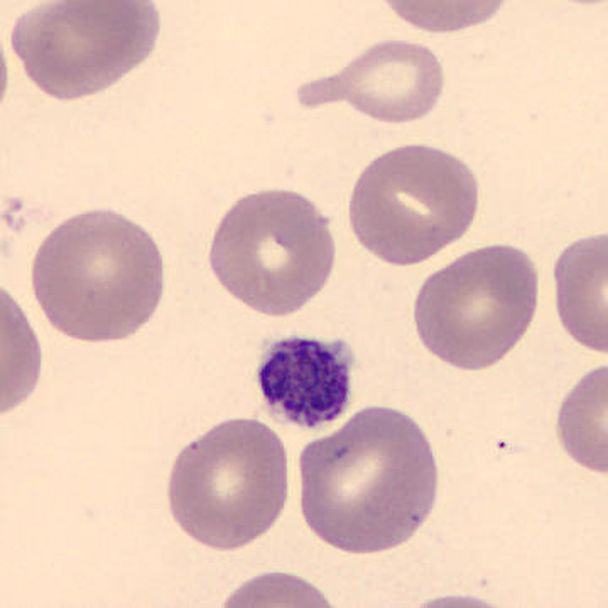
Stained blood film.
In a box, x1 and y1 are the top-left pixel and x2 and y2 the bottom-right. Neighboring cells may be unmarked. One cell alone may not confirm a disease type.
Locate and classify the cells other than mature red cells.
Giant platelet: x1=258 y1=339 x2=354 y2=424